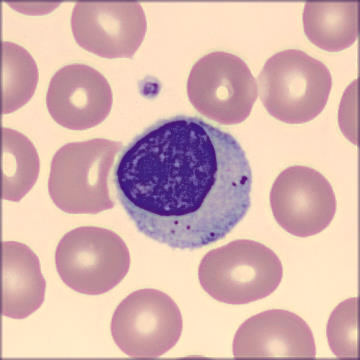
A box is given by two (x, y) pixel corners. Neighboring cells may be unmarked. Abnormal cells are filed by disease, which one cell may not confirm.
Blood smear, cell morphology.
(113, 114)-(253, 253): large granular lymphocyte